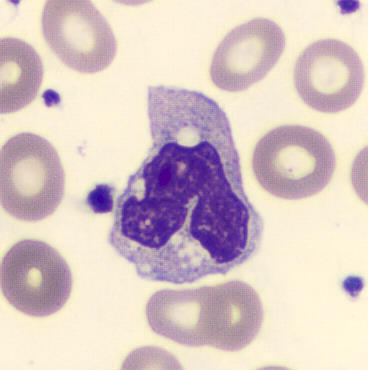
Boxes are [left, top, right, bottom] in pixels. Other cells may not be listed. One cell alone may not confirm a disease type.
Peripheral blood smear.
Monocyte: [108, 85, 262, 288]